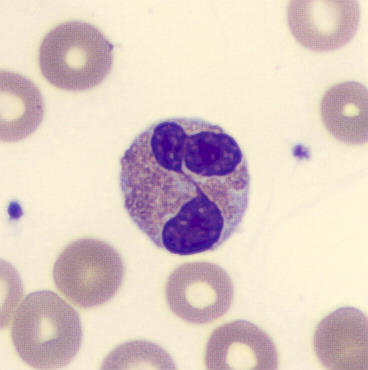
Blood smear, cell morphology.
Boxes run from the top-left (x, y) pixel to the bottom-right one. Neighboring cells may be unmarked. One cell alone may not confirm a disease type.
(116, 112) to (254, 260): eosinophil